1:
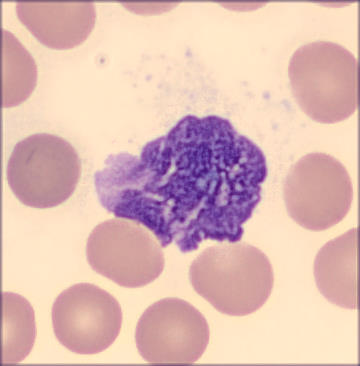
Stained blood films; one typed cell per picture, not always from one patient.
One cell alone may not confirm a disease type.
Lysed cell.
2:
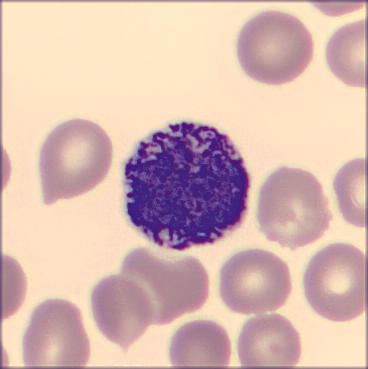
Basophil.
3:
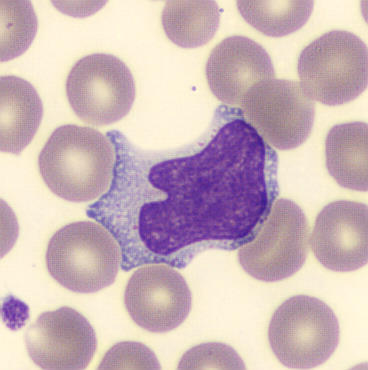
Hyperbasophilic/activated lymphocyte.